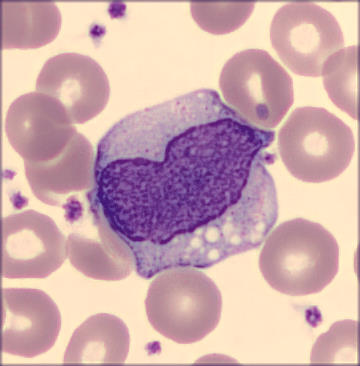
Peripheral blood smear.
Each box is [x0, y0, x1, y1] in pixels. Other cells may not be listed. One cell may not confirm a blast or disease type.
Monocyte: [89, 87, 279, 282]